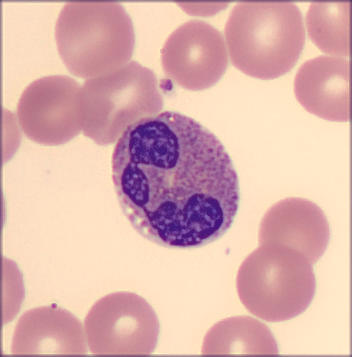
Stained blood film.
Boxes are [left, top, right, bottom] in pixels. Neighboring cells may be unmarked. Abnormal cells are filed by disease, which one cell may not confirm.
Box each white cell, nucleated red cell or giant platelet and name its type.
Eosinophil: [109, 111, 242, 251]